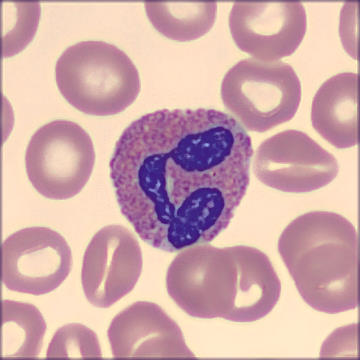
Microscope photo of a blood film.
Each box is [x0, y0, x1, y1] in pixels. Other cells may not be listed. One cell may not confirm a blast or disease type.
[109, 103, 253, 252]: eosinophil